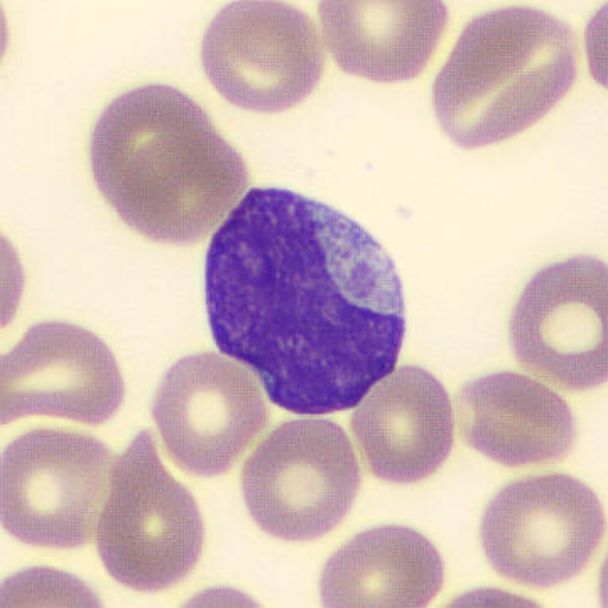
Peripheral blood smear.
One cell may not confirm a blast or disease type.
Cell type: myeloblast.